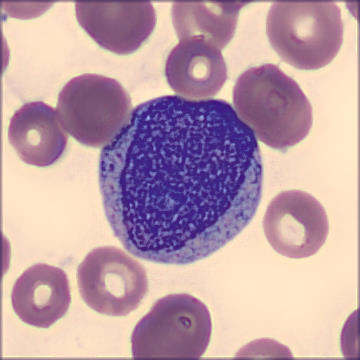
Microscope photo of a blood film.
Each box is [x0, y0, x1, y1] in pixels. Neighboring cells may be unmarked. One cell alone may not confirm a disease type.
[95, 94, 266, 266]: acute promyelocytic leukemia (AML-M3) cell